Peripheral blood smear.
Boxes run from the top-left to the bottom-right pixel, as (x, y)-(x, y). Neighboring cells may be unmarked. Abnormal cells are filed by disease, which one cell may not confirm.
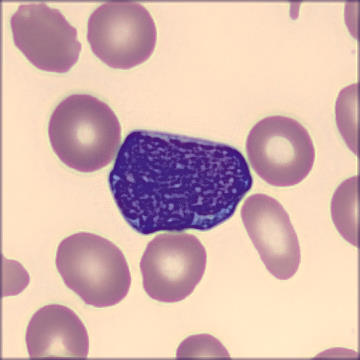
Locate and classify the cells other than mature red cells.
Lymphoblast: (106, 127)-(253, 236)